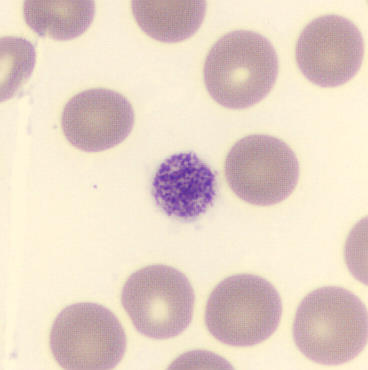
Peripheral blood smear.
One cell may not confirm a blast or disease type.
This is a giant platelet.